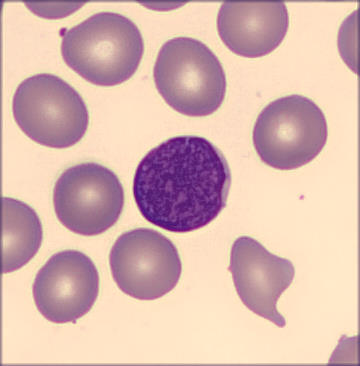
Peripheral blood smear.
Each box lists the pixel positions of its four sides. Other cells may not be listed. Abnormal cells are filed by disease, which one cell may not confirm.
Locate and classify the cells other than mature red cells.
Follicular lymphoma cell: left=130, top=132, right=231, bottom=234